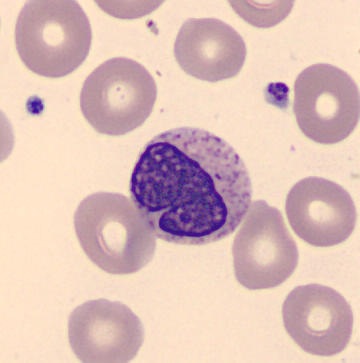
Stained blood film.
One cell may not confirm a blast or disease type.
This is a metamyelocyte.